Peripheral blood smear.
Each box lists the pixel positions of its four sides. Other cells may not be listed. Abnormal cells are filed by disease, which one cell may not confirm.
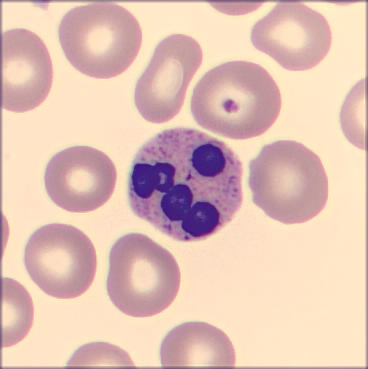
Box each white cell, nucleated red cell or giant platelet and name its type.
Neutrophil: left=127, top=125, right=243, bottom=242